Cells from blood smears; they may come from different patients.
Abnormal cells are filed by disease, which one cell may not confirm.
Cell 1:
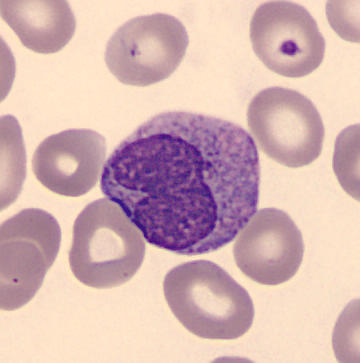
Metamyelocyte.
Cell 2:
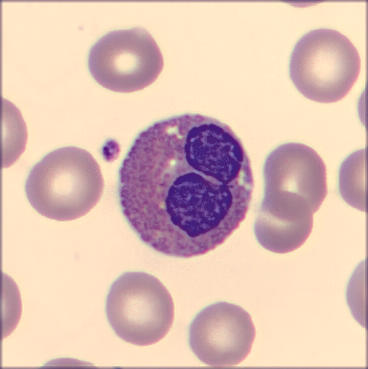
Eosinophil.
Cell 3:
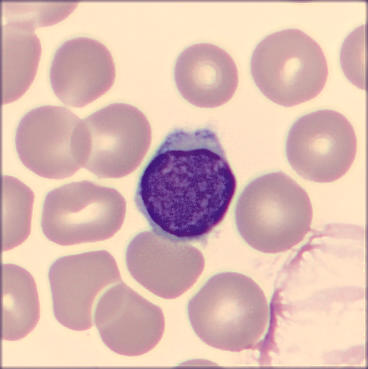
Chronic lymphocytic leukemia cell.
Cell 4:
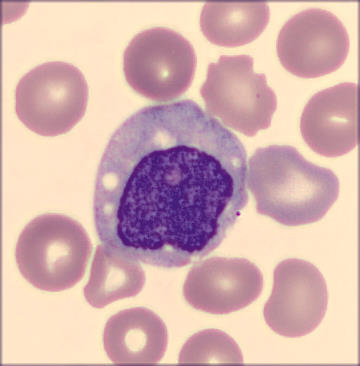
Monocyte.